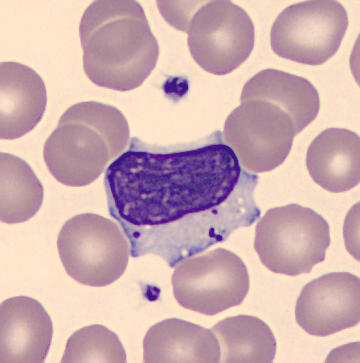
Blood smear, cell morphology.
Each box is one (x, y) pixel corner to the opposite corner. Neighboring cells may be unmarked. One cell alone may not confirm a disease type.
(103, 131) to (257, 267): large granular lymphocyte